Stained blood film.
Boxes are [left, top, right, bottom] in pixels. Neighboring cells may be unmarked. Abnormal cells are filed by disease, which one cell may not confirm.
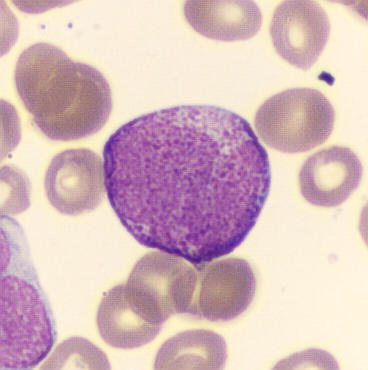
Acute promyelocytic leukemia (AML-M3) cell: [99, 99, 271, 264]